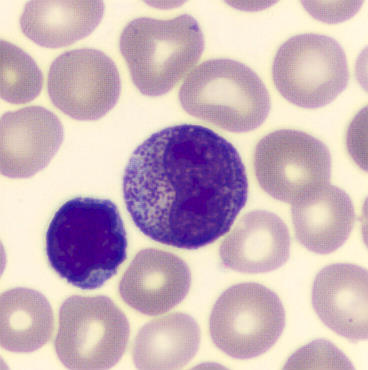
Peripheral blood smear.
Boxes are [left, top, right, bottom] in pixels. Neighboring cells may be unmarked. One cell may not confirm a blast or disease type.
Metamyelocyte: [120, 121, 251, 250]